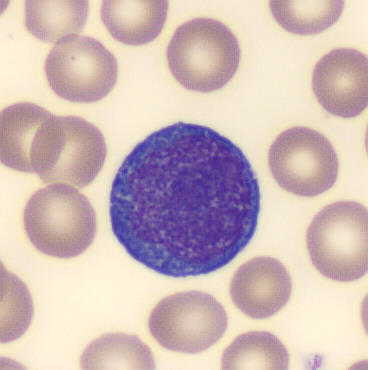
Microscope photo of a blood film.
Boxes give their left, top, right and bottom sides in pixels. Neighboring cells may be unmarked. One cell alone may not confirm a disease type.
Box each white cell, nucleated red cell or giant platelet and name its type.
Hyperbasophilic/activated lymphocyte: left=105, top=118, right=264, bottom=278